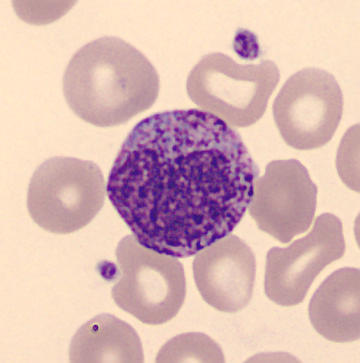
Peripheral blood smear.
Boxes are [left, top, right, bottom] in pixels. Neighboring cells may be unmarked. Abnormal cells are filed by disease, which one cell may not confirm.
Myelocyte: [105, 107, 257, 258]